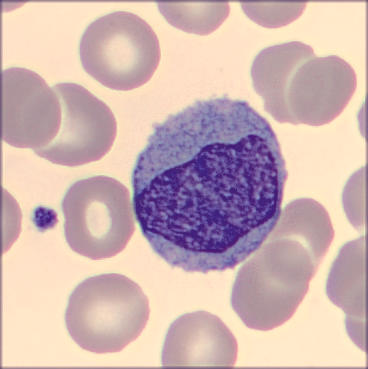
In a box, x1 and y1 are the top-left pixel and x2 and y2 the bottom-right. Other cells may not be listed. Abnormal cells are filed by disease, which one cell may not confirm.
Peripheral blood smear.
Monocyte: x1=130 y1=96 x2=288 y2=276